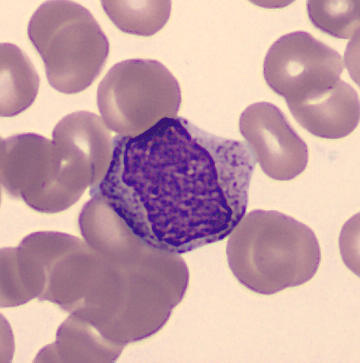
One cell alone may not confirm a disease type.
Stained blood film.
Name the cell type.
This is a myelocyte.